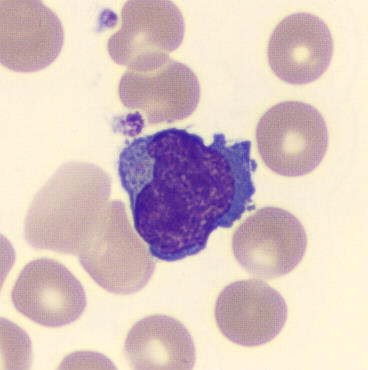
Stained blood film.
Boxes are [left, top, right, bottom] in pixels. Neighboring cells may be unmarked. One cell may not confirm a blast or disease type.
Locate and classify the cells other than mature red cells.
Hyperbasophilic/activated lymphocyte: [114, 124, 257, 263]